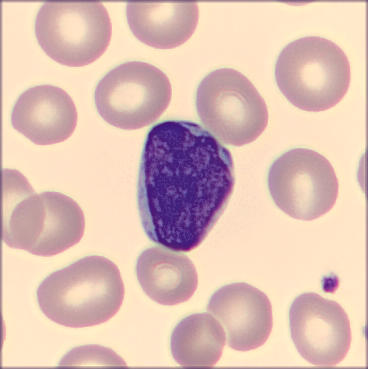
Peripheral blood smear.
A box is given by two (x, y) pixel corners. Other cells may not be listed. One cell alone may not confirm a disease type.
Chronic lymphocytic leukemia cell: (133, 118)-(235, 251)